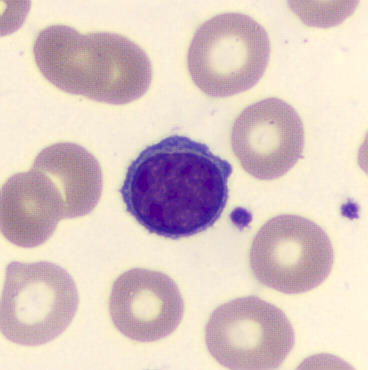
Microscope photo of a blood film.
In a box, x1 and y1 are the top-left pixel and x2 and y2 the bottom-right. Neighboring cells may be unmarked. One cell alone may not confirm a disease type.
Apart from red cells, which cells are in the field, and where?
Lymphocyte: x1=119 y1=131 x2=232 y2=243